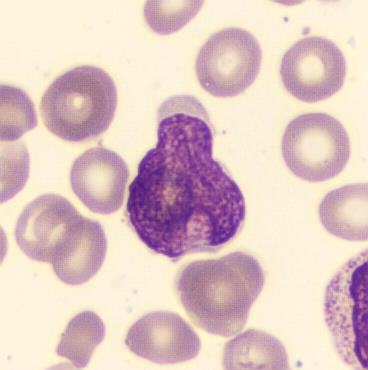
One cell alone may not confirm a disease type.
Stained blood film.
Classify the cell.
The cell is a lymphoblast.